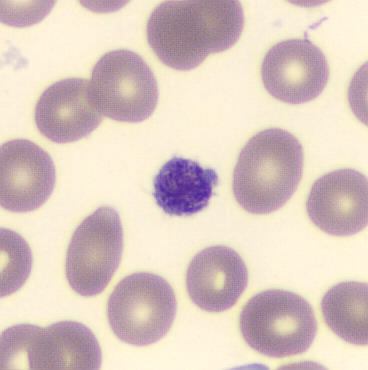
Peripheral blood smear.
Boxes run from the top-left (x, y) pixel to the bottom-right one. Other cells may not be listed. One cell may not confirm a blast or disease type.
(149, 156) to (222, 217): giant platelet